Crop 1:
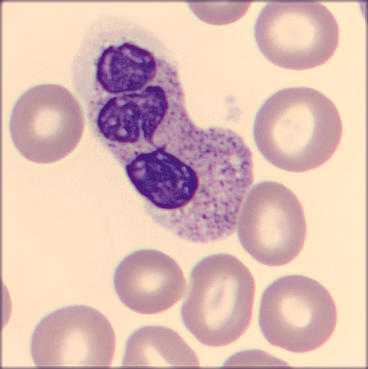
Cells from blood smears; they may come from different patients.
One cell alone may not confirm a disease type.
Neutrophil.
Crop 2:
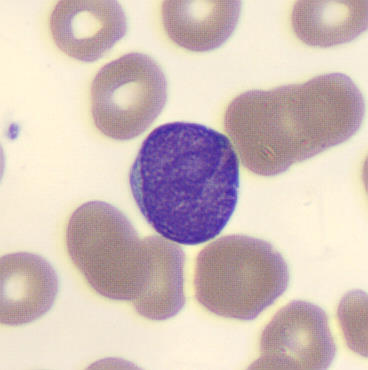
Undifferentiated blast.